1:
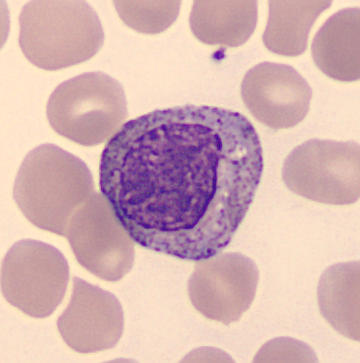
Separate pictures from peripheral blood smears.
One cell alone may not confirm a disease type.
Myelocyte.
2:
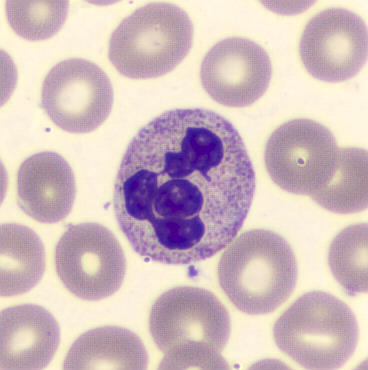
Neutrophil.
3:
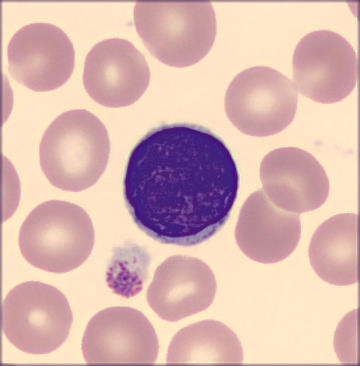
Sézary cell.
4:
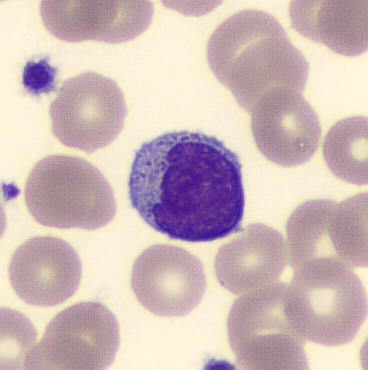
Large granular lymphocyte.